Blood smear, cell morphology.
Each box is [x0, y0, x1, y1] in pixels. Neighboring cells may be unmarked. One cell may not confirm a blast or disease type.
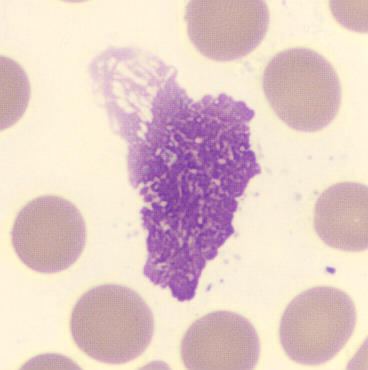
Lysed cell: [124, 78, 260, 304]